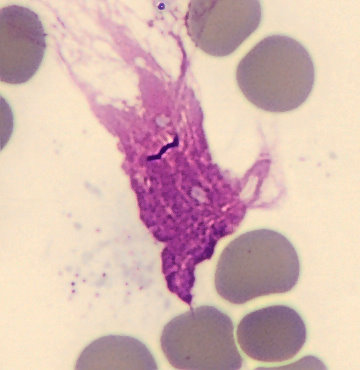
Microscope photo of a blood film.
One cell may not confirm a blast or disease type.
Cell type: lysed cell.